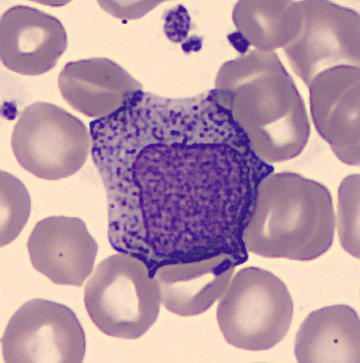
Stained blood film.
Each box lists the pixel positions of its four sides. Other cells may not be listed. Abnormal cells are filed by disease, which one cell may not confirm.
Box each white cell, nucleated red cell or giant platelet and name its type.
Promyelocyte: left=88, top=85, right=268, bottom=312